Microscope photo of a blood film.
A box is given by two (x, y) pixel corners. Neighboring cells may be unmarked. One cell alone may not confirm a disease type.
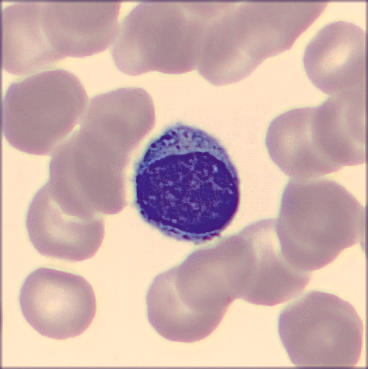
Large granular lymphocyte: (131, 120)-(241, 243)